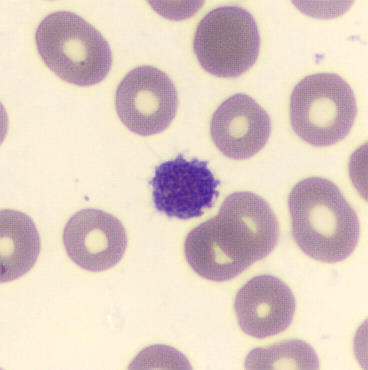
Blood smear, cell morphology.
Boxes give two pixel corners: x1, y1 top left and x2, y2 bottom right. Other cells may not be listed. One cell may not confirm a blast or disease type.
x1=146 y1=154 x2=223 y2=221: giant platelet